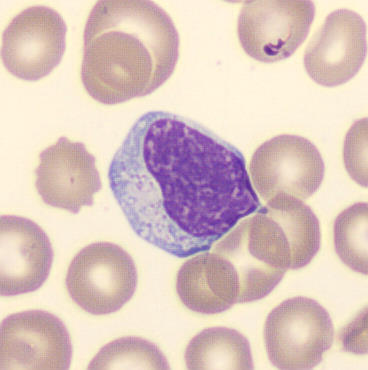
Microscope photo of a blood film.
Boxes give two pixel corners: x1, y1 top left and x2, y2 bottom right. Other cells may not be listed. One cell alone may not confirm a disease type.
Hyperbasophilic/activated lymphocyte: x1=104 y1=106 x2=259 y2=259